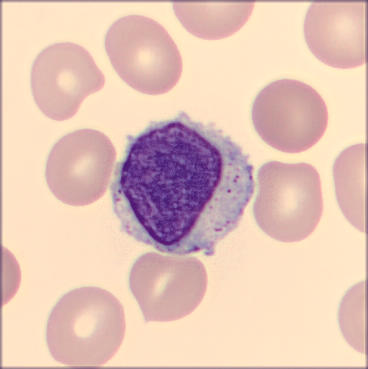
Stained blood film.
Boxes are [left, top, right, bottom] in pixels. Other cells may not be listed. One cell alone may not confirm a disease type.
[107, 114, 252, 258]: large granular lymphocyte